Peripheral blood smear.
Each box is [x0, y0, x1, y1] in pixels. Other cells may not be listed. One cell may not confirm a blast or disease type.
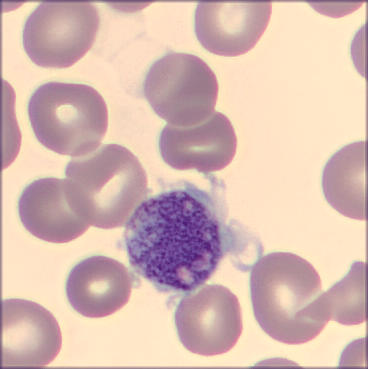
Giant platelet: [122, 178, 226, 295]